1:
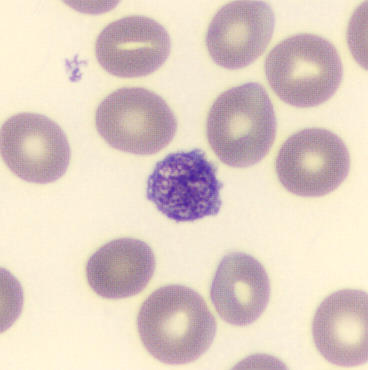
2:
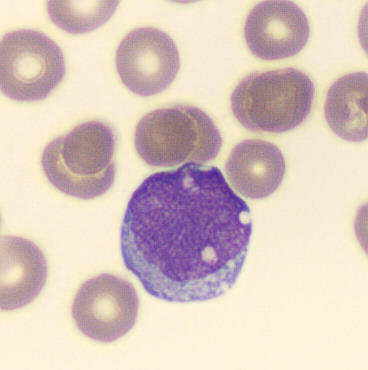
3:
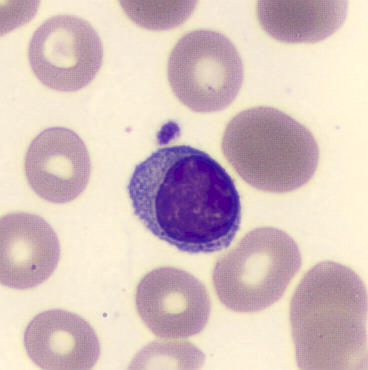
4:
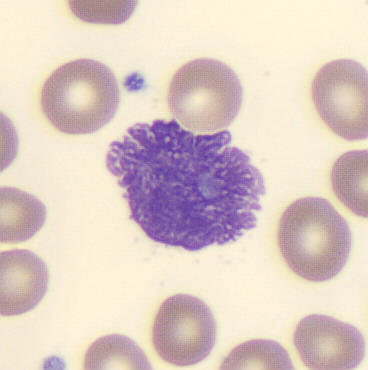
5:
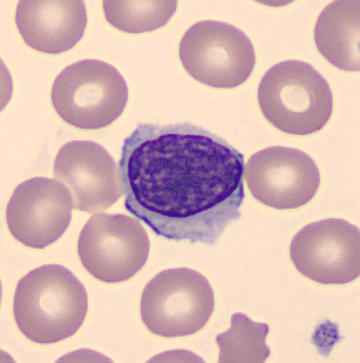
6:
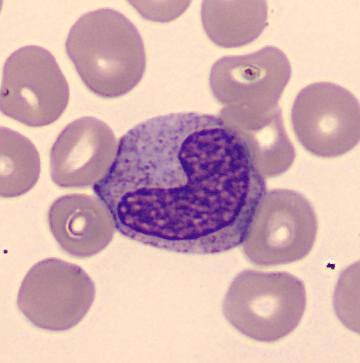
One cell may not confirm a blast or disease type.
Cells from blood smears; they may come from different patients.
1: giant platelet
2: undifferentiated blast
3: lymphocyte
4: lysed cell
5: chronic lymphocytic leukemia cell
6: metamyelocyte